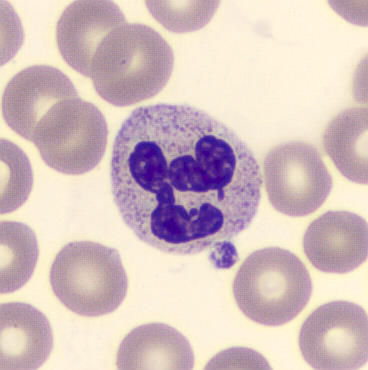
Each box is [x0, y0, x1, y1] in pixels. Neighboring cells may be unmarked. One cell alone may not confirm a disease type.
Stained blood film.
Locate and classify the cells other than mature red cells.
Neutrophil: [108, 100, 262, 257]